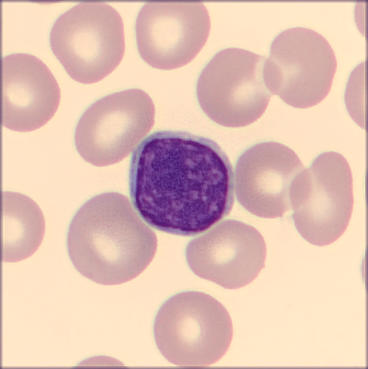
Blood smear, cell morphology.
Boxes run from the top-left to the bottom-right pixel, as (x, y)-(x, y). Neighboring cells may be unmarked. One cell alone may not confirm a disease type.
(128, 127)-(232, 236): lymphocyte